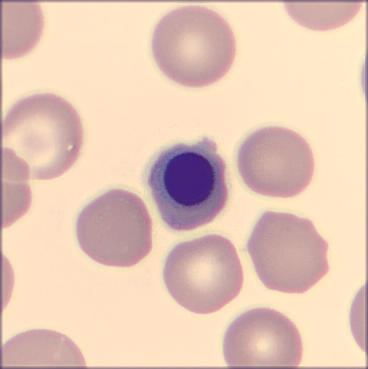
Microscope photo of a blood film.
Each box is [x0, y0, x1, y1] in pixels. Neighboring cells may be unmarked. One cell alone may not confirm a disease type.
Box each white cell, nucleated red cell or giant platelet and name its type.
Erythroblast: [145, 137, 230, 229]